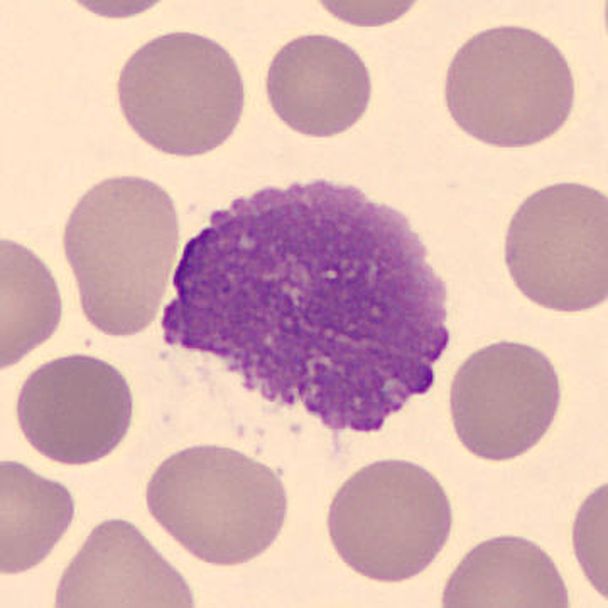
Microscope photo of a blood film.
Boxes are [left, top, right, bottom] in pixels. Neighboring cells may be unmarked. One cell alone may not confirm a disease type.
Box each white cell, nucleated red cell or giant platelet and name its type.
Lysed cell: [159, 178, 450, 434]